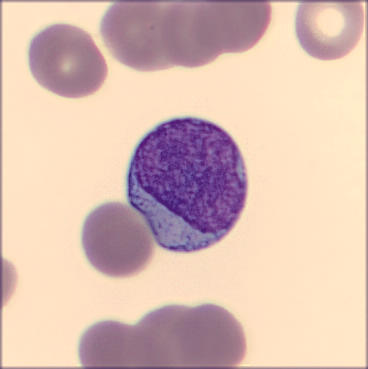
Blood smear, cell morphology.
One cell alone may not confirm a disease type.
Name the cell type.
Undifferentiated blast.